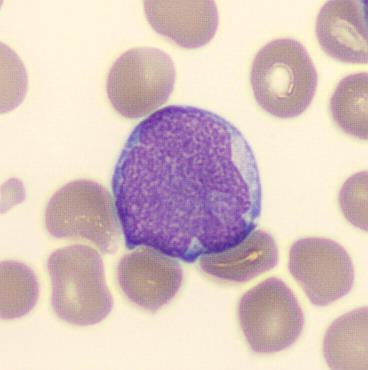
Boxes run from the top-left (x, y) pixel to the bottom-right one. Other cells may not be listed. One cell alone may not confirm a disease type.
Microscope photo of a blood film.
(108, 100) to (264, 264): monoblast